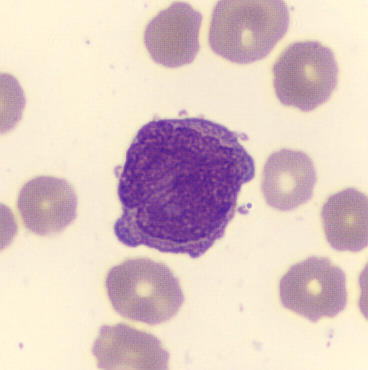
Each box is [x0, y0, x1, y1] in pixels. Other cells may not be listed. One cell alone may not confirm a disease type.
Microscope photo of a blood film.
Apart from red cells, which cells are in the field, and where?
Acute promyelocytic leukemia (AML-M3) cell: [111, 112, 253, 259]